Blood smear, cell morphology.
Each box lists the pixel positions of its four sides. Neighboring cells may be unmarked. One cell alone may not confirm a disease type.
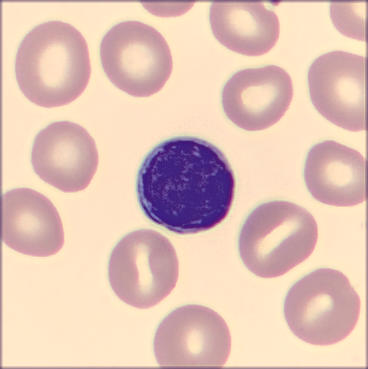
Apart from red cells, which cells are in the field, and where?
Chronic lymphocytic leukemia cell: left=133, top=133, right=235, bottom=234